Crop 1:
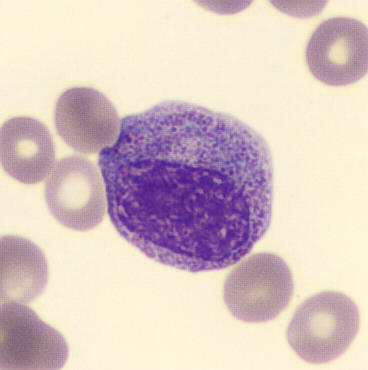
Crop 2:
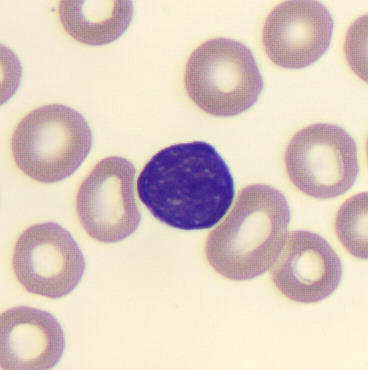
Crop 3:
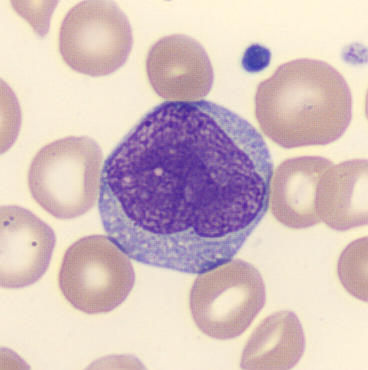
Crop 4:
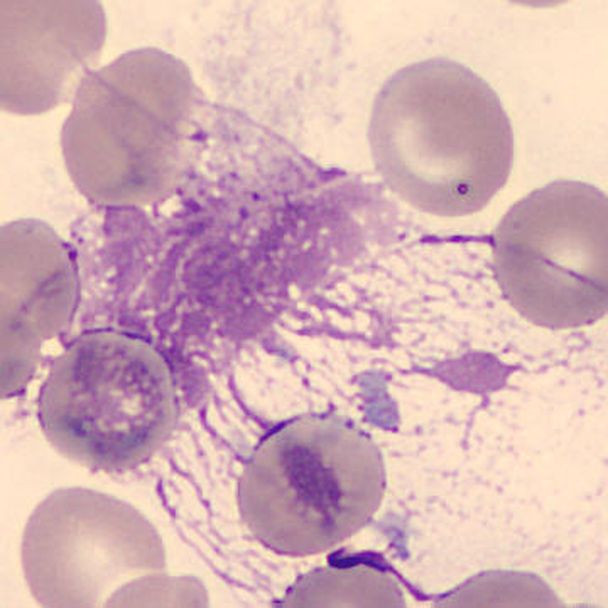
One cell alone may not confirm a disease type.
Stained blood films; one typed cell per picture, not always from one patient.
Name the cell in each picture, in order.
Crop 1: promyelocyte
Crop 2: lymphoblast
Crop 3: monoblast
Crop 4: lysed cell